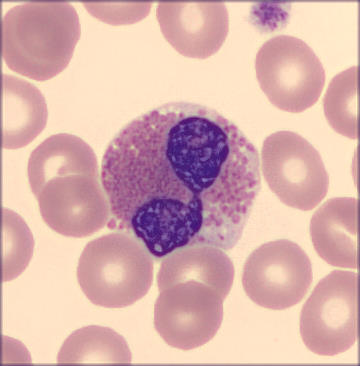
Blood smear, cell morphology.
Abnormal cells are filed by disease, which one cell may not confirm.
Eosinophil.